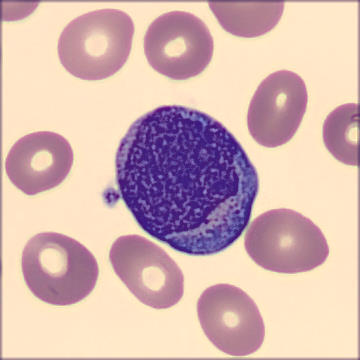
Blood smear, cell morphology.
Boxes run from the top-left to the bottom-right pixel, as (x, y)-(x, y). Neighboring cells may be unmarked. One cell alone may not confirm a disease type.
(114, 103)-(259, 255): acute promyelocytic leukemia (AML-M3) cell